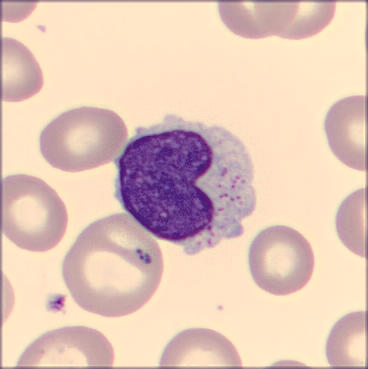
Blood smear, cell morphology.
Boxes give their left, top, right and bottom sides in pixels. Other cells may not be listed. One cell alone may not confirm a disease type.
Large granular lymphocyte: left=113, top=113, right=255, bottom=256